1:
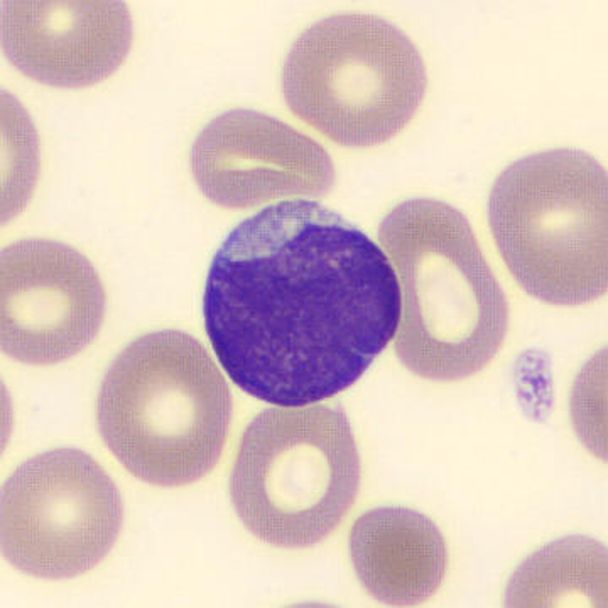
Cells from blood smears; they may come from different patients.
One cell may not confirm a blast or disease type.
Undifferentiated blast.
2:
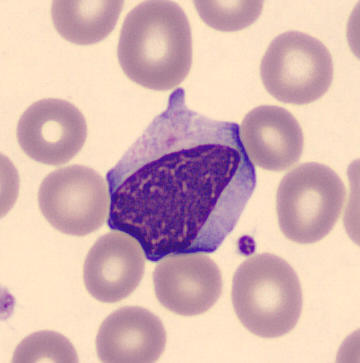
Hyperbasophilic/activated lymphocyte.
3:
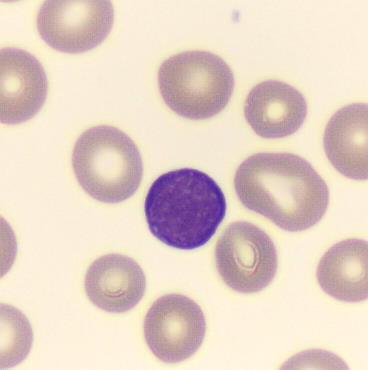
Follicular lymphoma cell.
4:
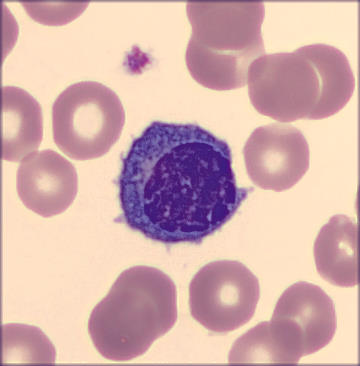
Hyperbasophilic/activated lymphocyte.